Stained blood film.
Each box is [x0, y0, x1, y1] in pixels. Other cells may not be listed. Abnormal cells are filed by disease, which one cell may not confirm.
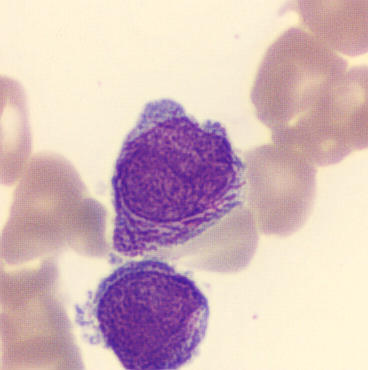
Acute promyelocytic leukemia (AML-M3) cell: [98, 80, 239, 256]